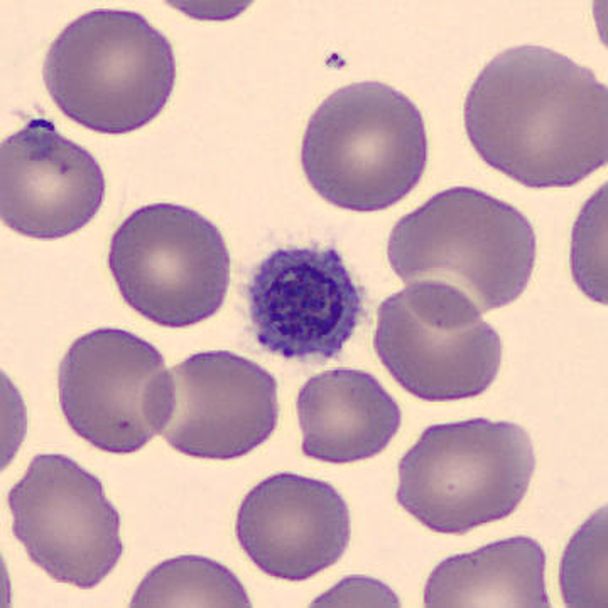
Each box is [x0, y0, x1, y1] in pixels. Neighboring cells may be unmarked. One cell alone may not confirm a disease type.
Blood smear, cell morphology.
[247, 239, 364, 364]: giant platelet